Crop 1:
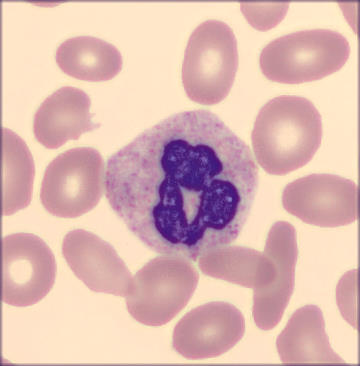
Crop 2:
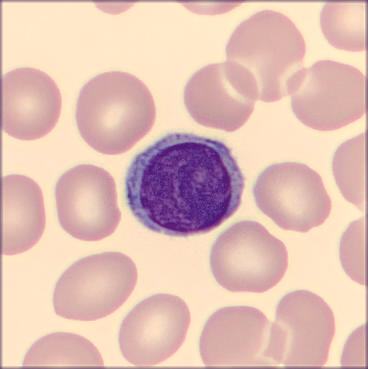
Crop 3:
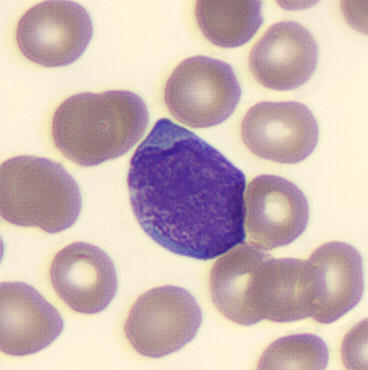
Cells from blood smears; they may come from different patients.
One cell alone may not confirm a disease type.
Crop 1: neutrophil
Crop 2: lymphocyte
Crop 3: undifferentiated blast